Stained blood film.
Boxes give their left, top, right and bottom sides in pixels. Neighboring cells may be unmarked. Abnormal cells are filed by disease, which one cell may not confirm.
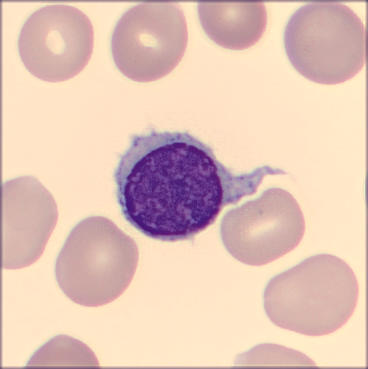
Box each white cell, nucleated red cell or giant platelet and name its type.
Marginal zone lymphoma cell: left=114, top=127, right=225, bottom=241